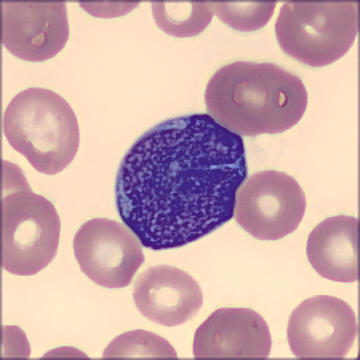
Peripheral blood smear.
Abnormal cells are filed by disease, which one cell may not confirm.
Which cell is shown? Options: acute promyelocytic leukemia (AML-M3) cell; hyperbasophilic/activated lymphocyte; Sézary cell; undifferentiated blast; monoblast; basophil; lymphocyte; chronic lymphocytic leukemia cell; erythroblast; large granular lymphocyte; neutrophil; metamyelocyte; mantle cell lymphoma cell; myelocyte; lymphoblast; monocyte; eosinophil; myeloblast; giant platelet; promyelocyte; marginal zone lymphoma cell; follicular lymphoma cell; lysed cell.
The cell is an undifferentiated blast.